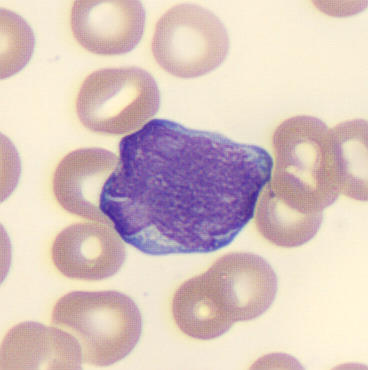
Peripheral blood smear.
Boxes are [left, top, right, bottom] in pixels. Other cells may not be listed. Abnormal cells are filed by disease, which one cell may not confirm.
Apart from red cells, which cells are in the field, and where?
Lymphoblast: [97, 114, 274, 257]